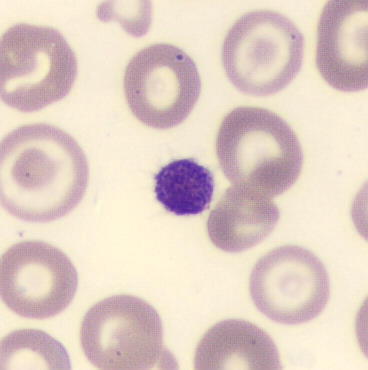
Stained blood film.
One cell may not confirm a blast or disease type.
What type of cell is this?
This is a giant platelet.